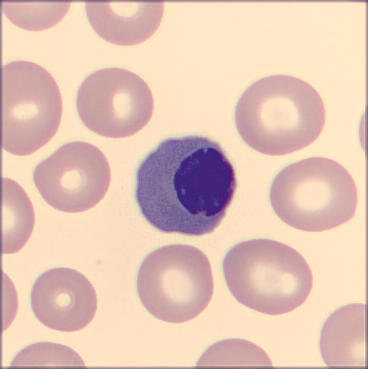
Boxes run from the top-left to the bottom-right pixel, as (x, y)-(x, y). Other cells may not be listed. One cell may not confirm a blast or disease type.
Peripheral blood smear.
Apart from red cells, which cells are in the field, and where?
Erythroblast: (133, 132)-(236, 236)